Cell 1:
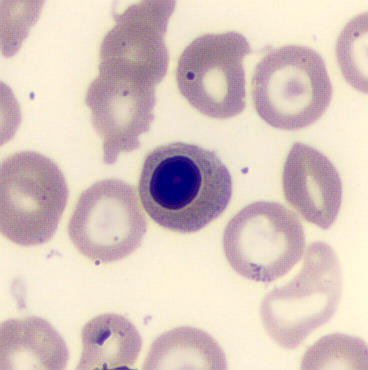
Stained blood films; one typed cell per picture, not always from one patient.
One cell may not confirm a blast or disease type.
Erythroblast.
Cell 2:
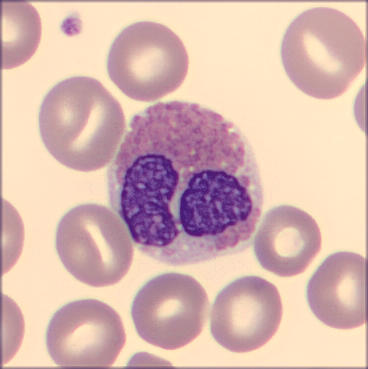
Eosinophil.
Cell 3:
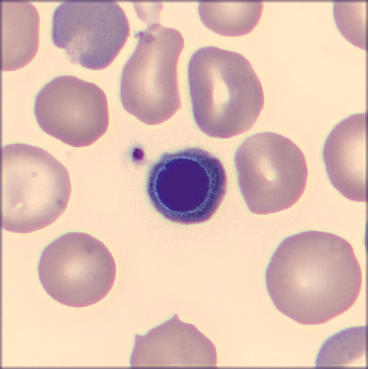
Erythroblast.
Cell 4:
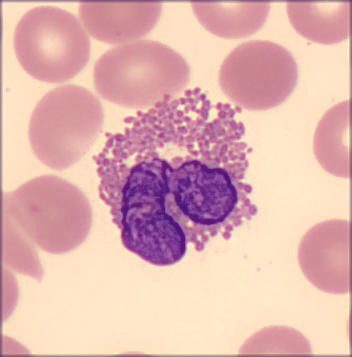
Eosinophil.
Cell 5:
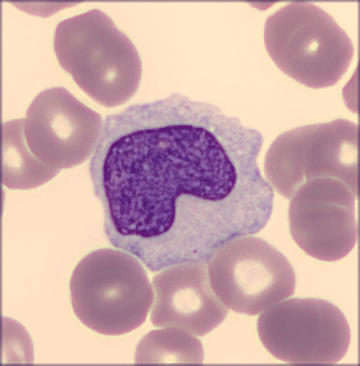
Monocyte.
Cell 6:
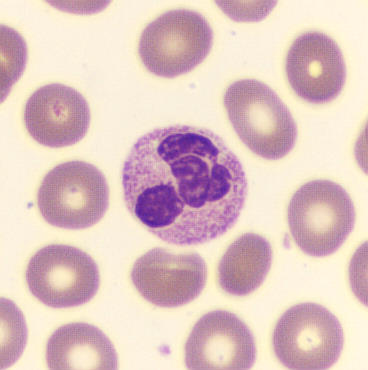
Neutrophil.